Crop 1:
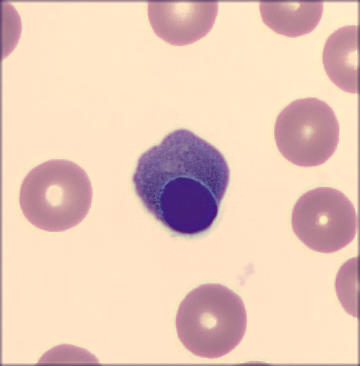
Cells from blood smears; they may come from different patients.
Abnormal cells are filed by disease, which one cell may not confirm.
Erythroblast.
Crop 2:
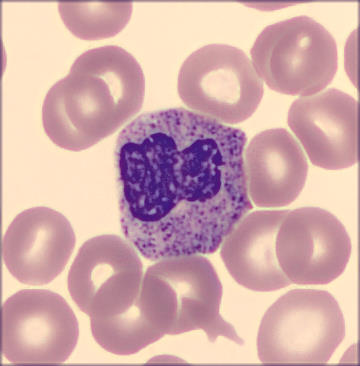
Neutrophil.